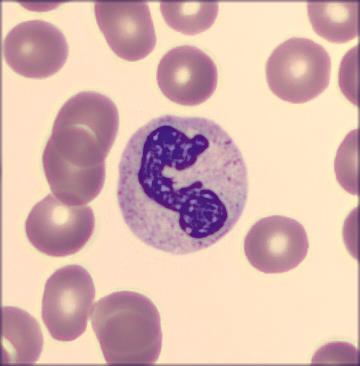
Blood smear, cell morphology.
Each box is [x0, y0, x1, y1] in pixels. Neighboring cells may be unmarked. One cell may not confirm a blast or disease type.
[115, 113, 250, 258]: neutrophil